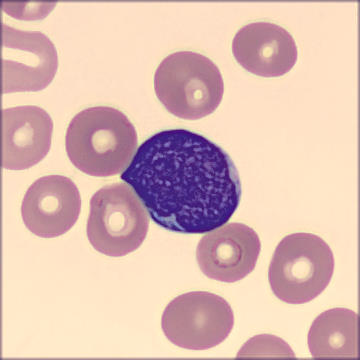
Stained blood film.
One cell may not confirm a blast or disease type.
Classified as a lymphoblast.